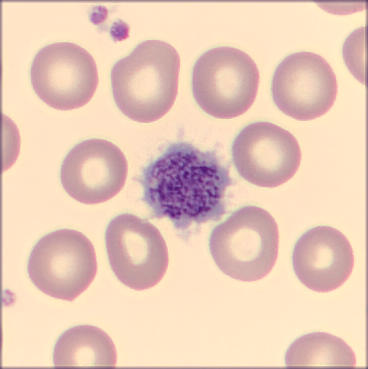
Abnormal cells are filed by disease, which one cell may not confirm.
Microscope photo of a blood film.
The cell is a giant platelet.